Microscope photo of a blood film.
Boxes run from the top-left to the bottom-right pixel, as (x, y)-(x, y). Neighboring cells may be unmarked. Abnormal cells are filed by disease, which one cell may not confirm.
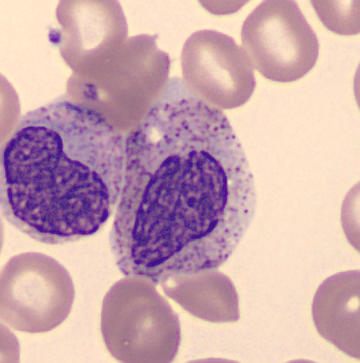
(1, 98)-(123, 247): myelocyte
(109, 82)-(256, 287): myelocyte